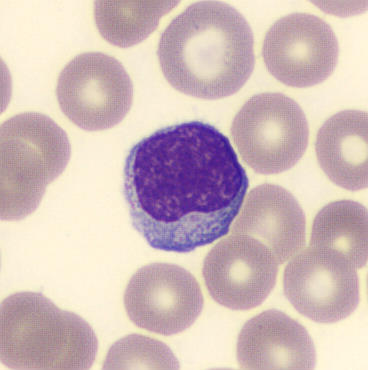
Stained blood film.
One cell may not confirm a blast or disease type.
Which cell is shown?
Hyperbasophilic/activated lymphocyte.